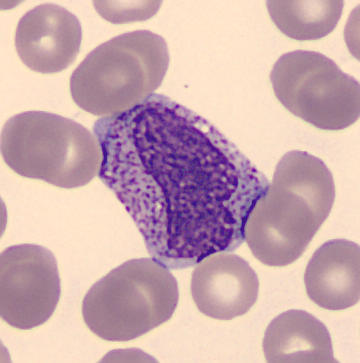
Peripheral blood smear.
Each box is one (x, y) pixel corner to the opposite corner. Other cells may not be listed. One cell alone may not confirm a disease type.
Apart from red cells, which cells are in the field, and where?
Myelocyte: (92, 90) to (264, 272)